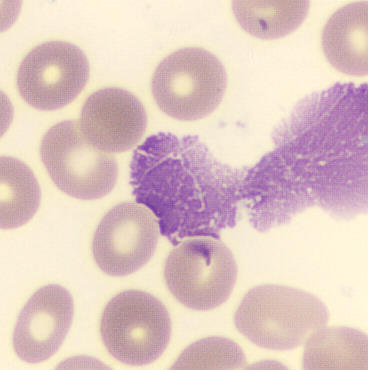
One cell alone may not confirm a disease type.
Peripheral blood smear.
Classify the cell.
This is a lysed cell.